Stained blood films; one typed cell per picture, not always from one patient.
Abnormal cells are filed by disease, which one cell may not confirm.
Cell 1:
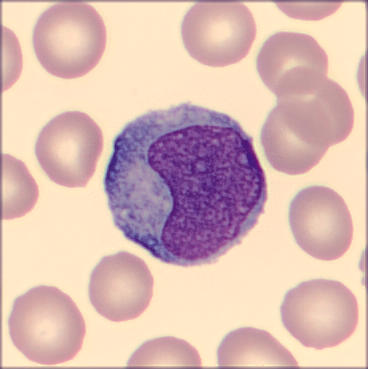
Hyperbasophilic/activated lymphocyte.
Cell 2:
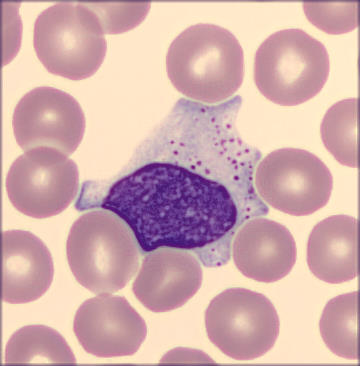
Large granular lymphocyte.